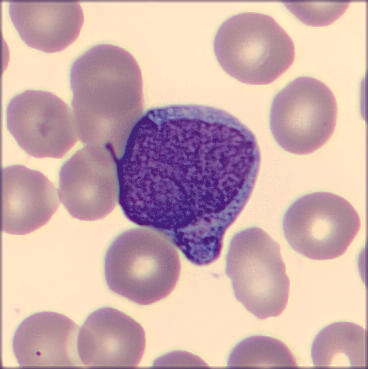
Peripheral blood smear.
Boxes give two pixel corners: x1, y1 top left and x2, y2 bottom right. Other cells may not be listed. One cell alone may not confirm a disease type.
Myeloblast: x1=114 y1=102 x2=261 y2=265